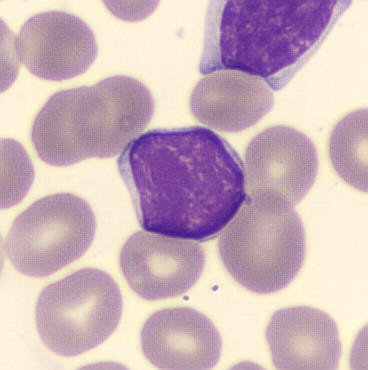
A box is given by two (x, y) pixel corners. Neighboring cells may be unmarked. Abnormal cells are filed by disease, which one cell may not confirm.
Blood smear, cell morphology.
Chronic lymphocytic leukemia cell: (119, 124)-(246, 241)